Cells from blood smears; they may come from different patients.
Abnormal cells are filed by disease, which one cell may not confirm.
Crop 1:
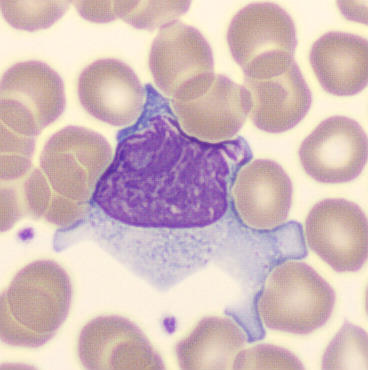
Hyperbasophilic/activated lymphocyte.
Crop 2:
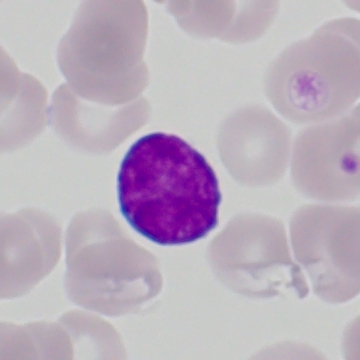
Follicular lymphoma cell.
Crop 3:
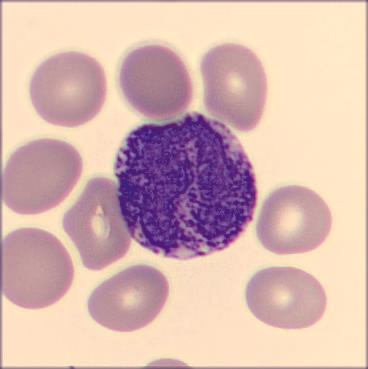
Basophil.
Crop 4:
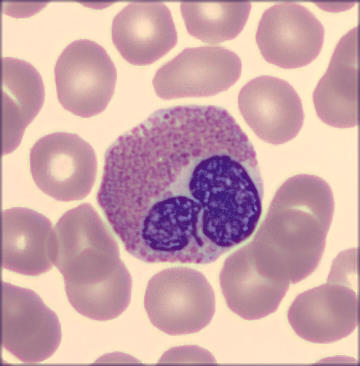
Eosinophil.